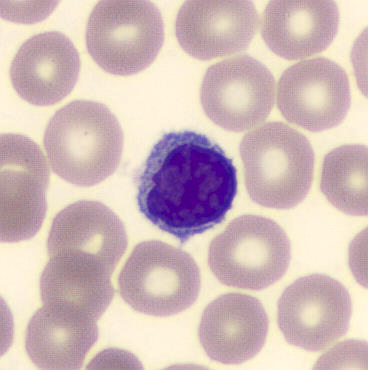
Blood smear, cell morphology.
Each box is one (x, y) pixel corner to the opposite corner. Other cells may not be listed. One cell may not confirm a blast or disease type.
Lymphocyte: (133, 125) to (239, 239)